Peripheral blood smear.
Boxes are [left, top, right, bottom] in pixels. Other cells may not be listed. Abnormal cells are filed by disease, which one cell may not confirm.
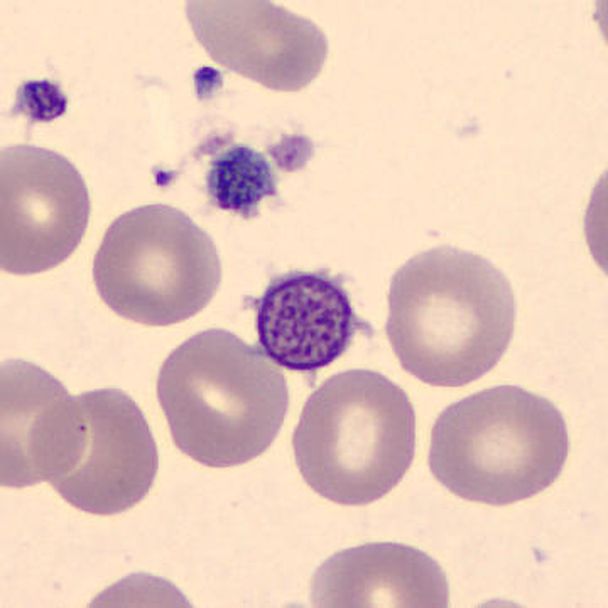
[255, 266, 356, 370]: giant platelet